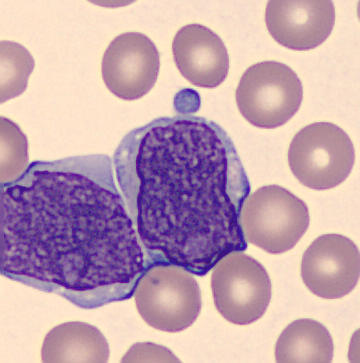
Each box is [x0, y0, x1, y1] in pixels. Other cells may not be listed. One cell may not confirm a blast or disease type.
Peripheral blood smear.
Lymphoblast: [0, 154, 146, 308]
Lymphoblast: [112, 100, 251, 278]